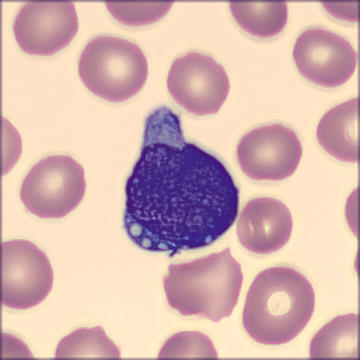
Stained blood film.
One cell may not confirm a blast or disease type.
This is a lymphoblast.